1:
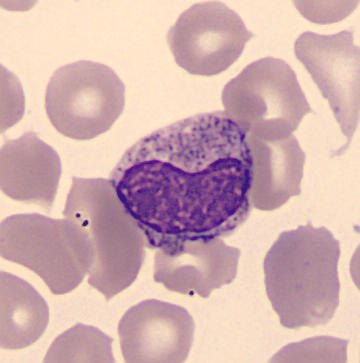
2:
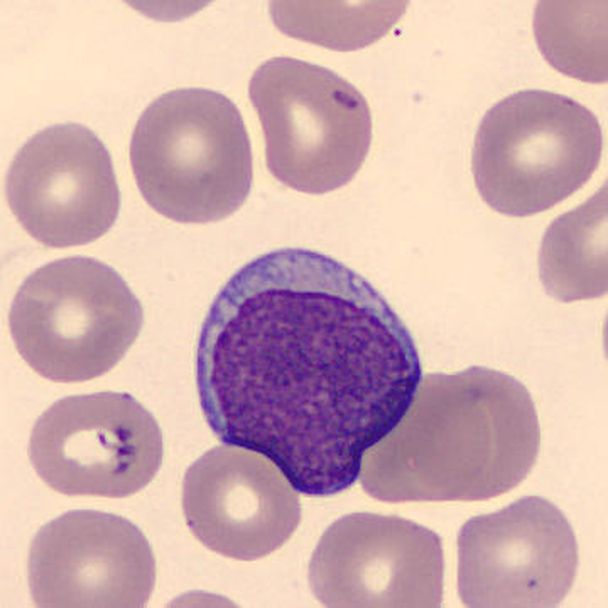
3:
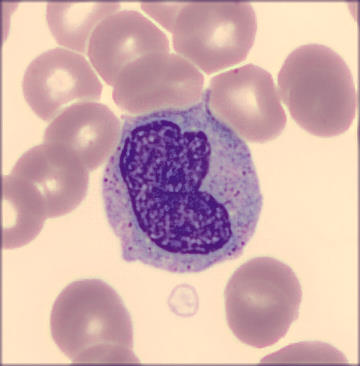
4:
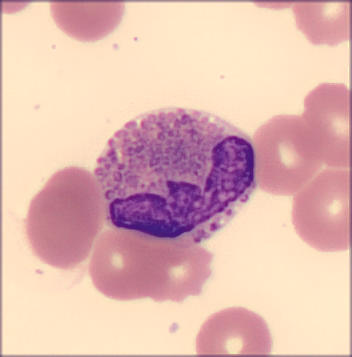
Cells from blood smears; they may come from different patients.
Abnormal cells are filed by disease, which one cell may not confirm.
1: metamyelocyte
2: undifferentiated blast
3: monocyte
4: eosinophil